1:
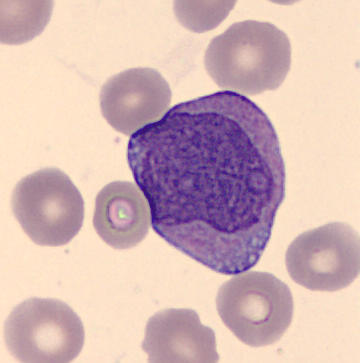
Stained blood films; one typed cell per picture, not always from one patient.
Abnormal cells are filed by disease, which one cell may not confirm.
Acute promyelocytic leukemia (AML-M3) cell.
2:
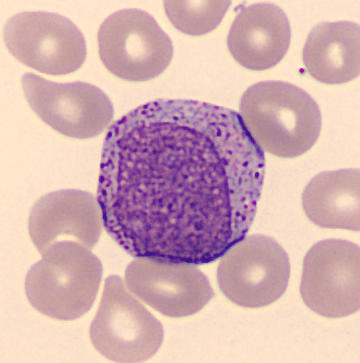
Promyelocyte.